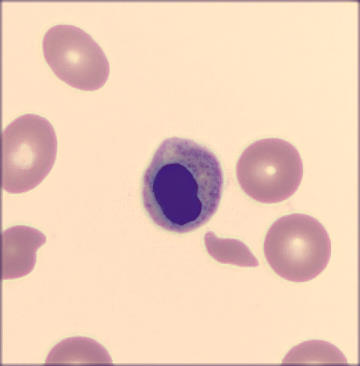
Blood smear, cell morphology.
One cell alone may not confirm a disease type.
The cell is an erythroblast.